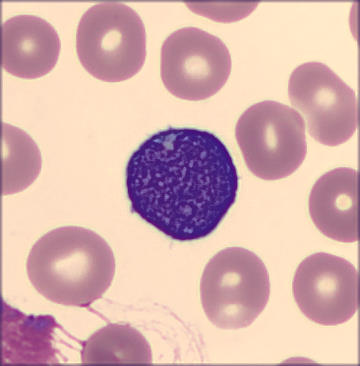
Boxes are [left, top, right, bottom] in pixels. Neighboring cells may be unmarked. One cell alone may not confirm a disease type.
Peripheral blood smear.
Lymphoblast: [123, 124, 239, 242]